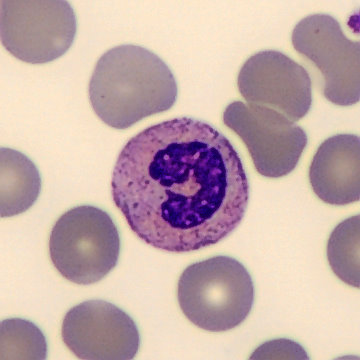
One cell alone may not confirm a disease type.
Peripheral blood smear.
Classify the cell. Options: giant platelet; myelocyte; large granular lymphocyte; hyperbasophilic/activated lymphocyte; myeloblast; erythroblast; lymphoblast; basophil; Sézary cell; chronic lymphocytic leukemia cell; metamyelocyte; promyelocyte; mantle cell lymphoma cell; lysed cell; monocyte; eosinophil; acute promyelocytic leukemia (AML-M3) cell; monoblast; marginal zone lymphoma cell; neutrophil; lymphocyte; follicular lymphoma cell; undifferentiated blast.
Neutrophil.